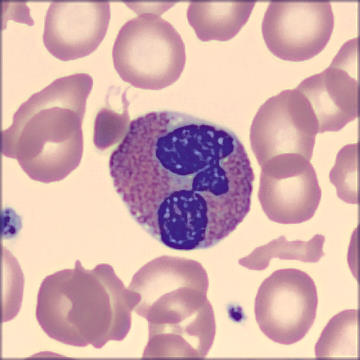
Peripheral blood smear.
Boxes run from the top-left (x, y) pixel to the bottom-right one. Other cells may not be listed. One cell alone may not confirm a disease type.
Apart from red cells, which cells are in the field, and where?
Eosinophil: (108, 107) to (255, 253)